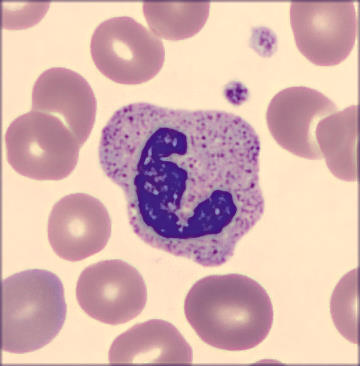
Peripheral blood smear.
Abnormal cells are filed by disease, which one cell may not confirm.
This is a neutrophil.